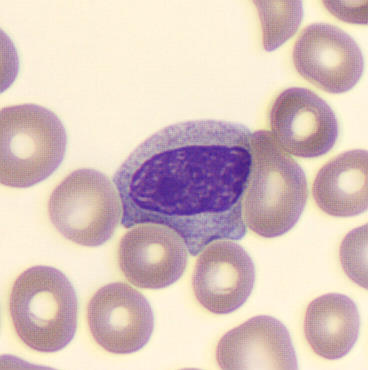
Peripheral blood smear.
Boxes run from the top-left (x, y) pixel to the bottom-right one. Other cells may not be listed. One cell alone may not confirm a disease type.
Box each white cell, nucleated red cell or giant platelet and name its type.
Myelocyte: (109, 117) to (260, 256)